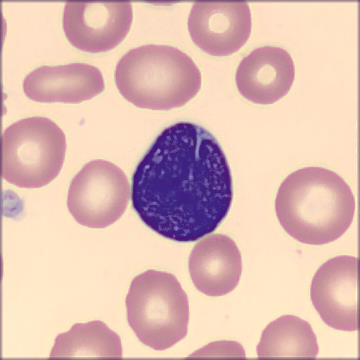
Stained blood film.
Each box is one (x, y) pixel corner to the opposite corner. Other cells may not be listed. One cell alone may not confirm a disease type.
Undifferentiated blast: (129, 118) to (235, 243)